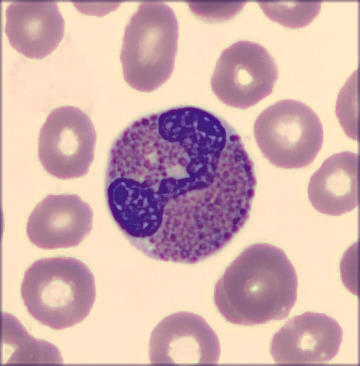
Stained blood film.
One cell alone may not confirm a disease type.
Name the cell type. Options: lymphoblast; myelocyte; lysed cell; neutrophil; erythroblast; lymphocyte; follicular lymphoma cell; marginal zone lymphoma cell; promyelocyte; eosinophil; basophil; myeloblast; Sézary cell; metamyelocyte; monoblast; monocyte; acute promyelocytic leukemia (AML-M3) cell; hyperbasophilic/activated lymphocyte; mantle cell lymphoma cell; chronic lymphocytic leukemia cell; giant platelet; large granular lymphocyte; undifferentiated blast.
The cell is an eosinophil.